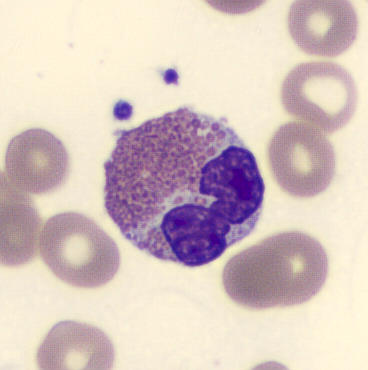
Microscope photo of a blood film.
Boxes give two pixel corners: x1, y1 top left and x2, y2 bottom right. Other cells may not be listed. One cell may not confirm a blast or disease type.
Eosinophil: x1=99 y1=106 x2=267 y2=268